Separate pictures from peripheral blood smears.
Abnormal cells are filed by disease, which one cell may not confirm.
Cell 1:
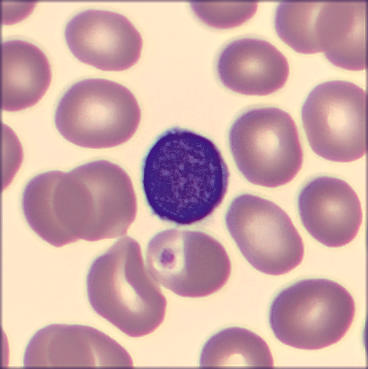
Lymphocyte.
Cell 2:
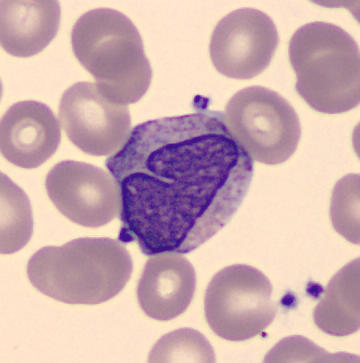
Metamyelocyte.
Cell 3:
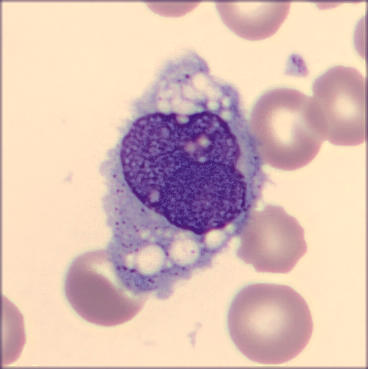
Monocyte.